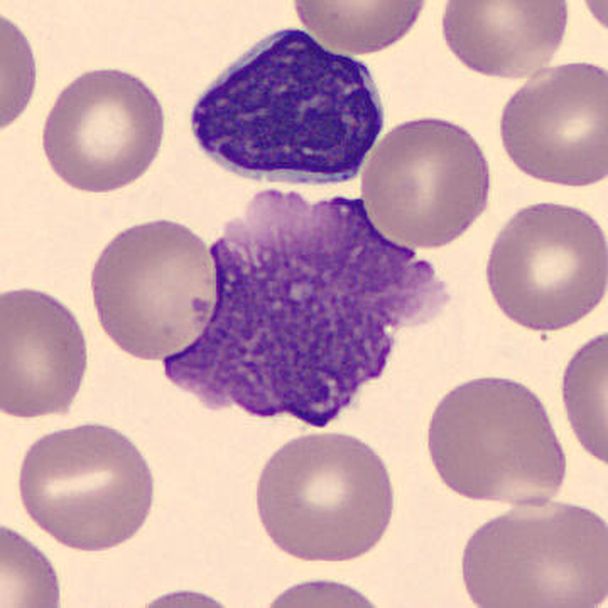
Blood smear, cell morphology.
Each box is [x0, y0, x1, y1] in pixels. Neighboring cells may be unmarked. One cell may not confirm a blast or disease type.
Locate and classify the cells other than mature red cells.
Lysed cell: [157, 189, 443, 428]
Lymphocyte: [168, 28, 396, 164]